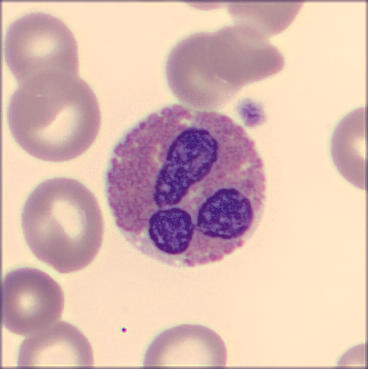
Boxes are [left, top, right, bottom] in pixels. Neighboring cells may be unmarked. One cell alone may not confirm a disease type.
Microscope photo of a blood film.
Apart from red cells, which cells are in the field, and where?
Eosinophil: [102, 104, 266, 269]